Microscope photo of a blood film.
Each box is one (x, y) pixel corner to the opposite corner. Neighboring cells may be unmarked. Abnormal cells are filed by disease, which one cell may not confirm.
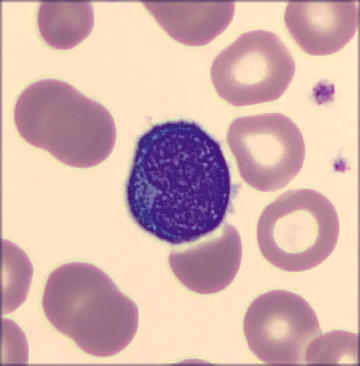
(123, 117) to (234, 246): hyperbasophilic/activated lymphocyte